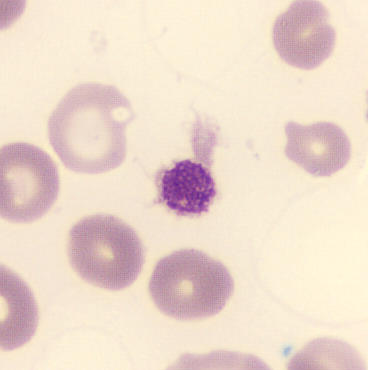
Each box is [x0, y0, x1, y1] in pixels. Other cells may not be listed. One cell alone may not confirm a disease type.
Microscope photo of a blood film.
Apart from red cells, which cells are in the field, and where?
Giant platelet: [152, 157, 220, 218]